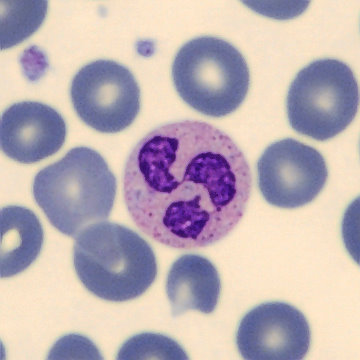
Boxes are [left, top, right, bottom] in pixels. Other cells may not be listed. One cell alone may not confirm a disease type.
Peripheral blood smear.
Neutrophil: [121, 117, 254, 252]